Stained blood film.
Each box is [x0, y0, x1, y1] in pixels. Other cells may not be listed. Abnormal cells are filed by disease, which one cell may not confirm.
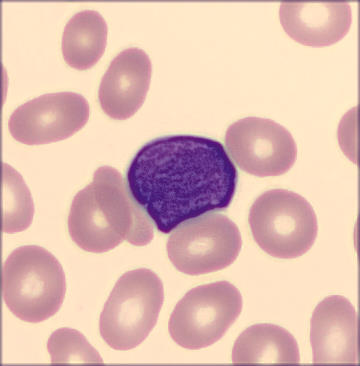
[125, 132, 238, 233]: lymphoblast